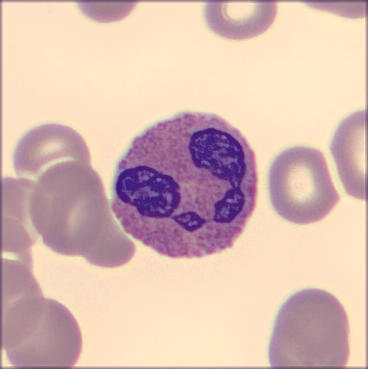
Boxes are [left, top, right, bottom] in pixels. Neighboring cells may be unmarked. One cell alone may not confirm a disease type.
Microscope photo of a blood film.
Eosinophil: [111, 107, 259, 259]